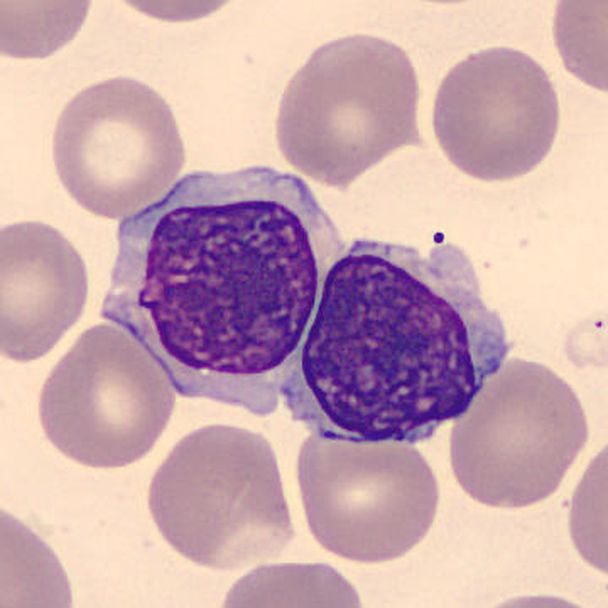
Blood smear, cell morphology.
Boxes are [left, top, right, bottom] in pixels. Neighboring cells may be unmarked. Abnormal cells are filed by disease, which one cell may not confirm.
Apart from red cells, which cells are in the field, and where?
Marginal zone lymphoma cell: [104, 164, 339, 414]
Marginal zone lymphoma cell: [285, 236, 508, 446]